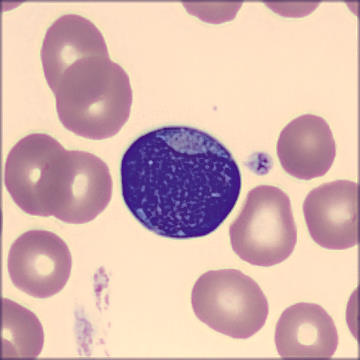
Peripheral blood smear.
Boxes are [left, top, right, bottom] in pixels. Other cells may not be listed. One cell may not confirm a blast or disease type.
Undifferentiated blast: [118, 122, 243, 241]